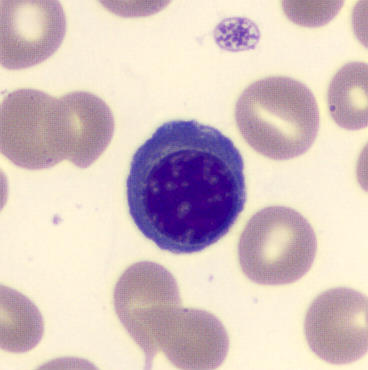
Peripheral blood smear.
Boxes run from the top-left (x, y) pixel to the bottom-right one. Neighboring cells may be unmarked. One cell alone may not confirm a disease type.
(123, 117) to (250, 257): erythroblast